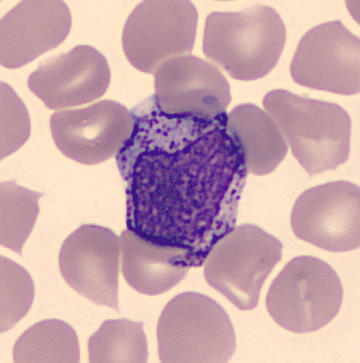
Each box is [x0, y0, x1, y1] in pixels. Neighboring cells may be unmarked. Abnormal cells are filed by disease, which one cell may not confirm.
Peripheral blood smear.
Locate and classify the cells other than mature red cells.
Myelocyte: [115, 94, 250, 266]